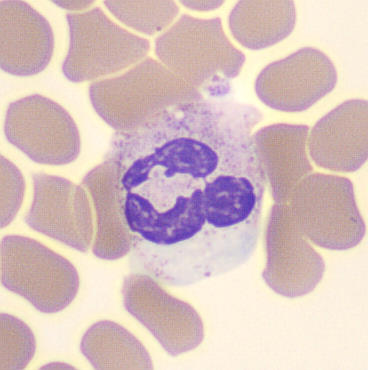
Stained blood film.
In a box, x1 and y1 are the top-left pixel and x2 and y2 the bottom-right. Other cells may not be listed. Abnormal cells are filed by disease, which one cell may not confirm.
Neutrophil: x1=108 y1=98 x2=270 y2=288